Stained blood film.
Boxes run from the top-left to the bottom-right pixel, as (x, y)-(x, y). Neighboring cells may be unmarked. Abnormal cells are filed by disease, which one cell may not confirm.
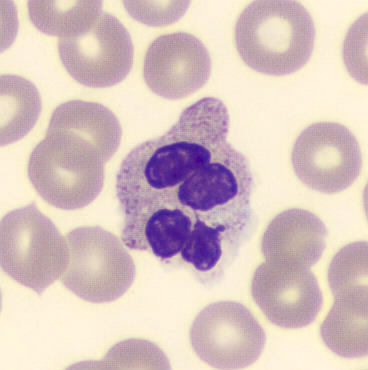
Neutrophil: (113, 99)-(257, 284)